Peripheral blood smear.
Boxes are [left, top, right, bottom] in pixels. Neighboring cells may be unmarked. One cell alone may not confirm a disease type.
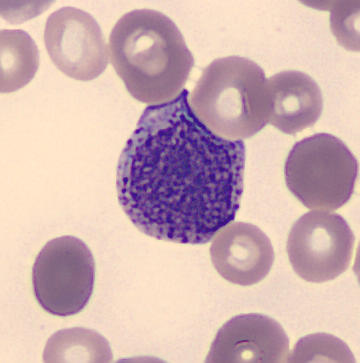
Myelocyte: [112, 92, 247, 246]